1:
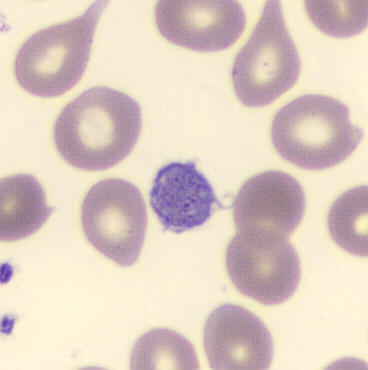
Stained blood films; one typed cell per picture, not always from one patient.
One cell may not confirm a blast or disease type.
Giant platelet.
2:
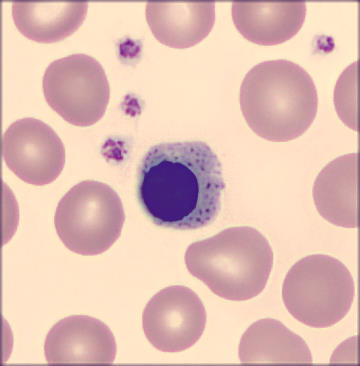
Erythroblast.
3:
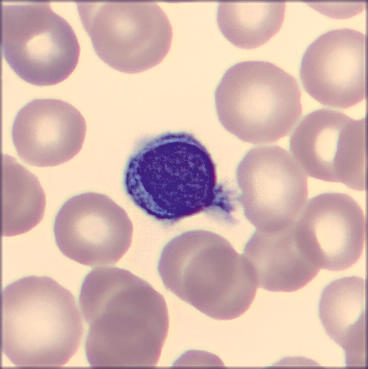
Lymphocyte.
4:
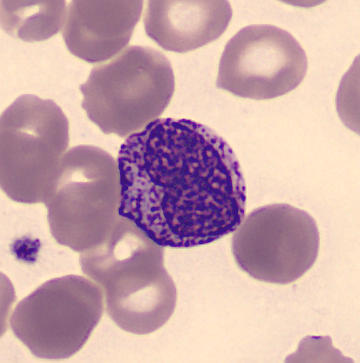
Metamyelocyte.